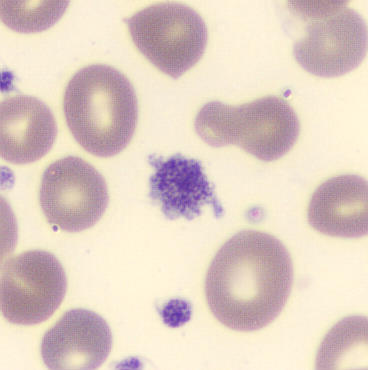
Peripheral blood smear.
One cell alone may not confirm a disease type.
Classified as a giant platelet.